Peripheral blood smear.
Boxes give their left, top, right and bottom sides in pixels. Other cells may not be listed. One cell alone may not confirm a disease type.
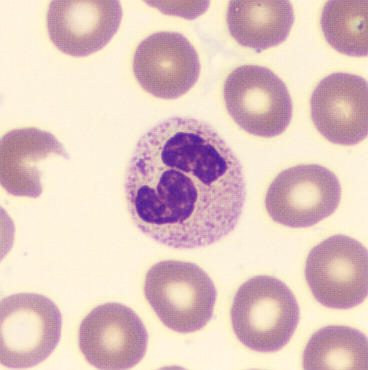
Neutrophil: left=122, top=112, right=247, bottom=250